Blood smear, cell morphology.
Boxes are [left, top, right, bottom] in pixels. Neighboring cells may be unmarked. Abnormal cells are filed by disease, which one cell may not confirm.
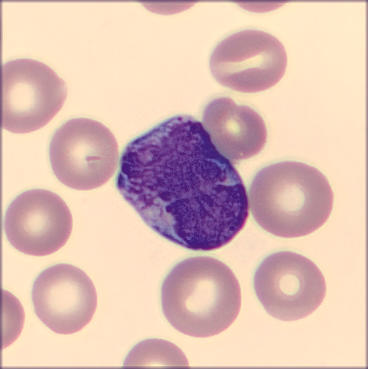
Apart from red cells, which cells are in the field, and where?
Myeloblast: [114, 112, 249, 252]